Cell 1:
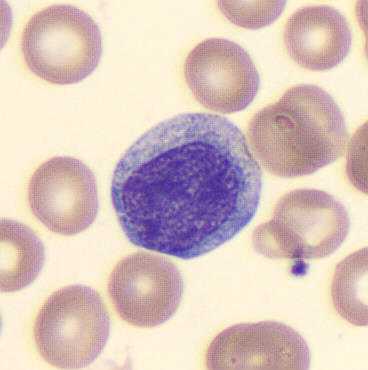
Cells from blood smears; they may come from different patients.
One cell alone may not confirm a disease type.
Myelocyte.
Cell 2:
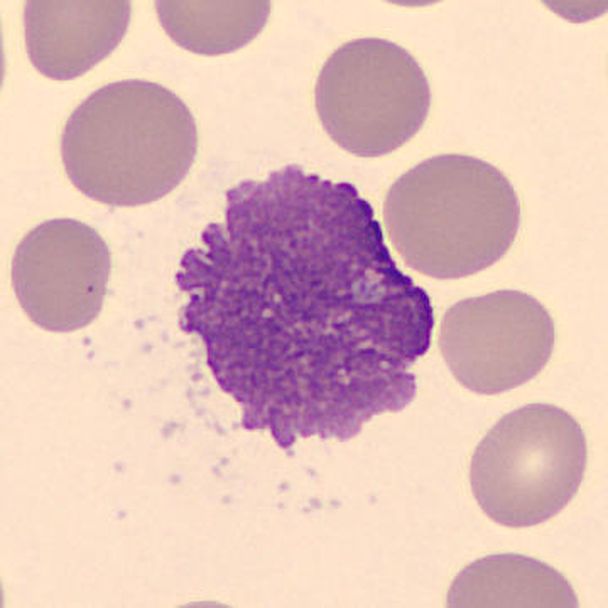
Lysed cell.
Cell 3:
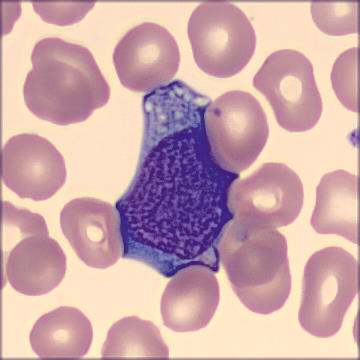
Lymphoblast.
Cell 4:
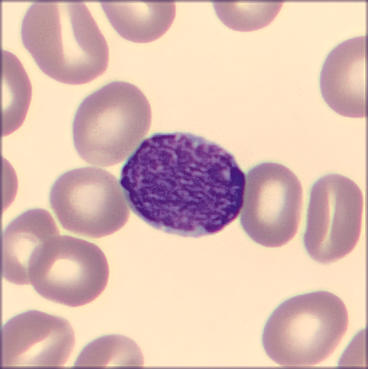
Lymphoblast.
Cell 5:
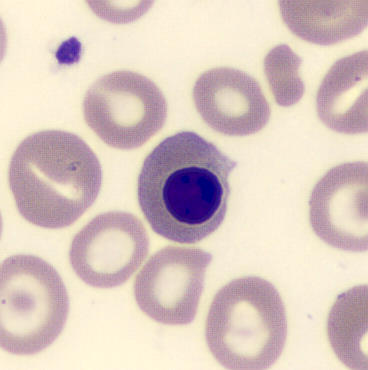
Erythroblast.
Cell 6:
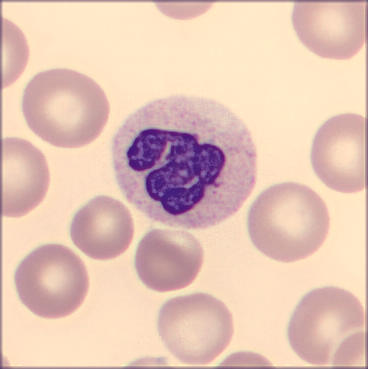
Neutrophil.